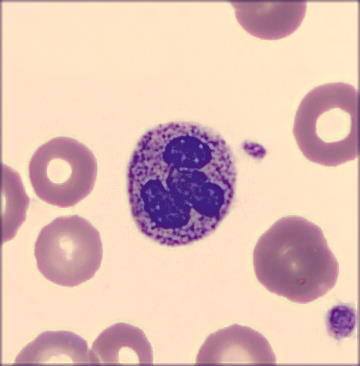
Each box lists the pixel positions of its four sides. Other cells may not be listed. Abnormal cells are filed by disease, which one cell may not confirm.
Blood smear, cell morphology.
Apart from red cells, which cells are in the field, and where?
Neutrophil: left=124, top=118, right=238, bottom=247